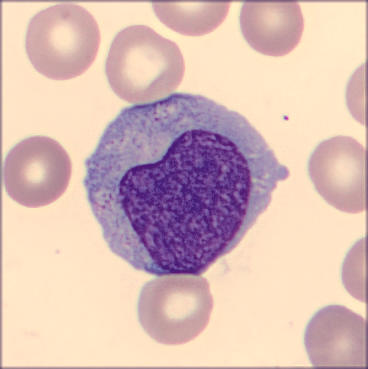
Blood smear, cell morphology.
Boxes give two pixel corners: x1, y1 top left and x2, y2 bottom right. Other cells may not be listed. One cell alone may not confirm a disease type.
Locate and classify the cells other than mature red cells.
Hyperbasophilic/activated lymphocyte: x1=82 y1=88 x2=281 y2=279